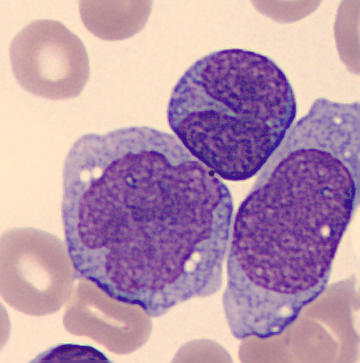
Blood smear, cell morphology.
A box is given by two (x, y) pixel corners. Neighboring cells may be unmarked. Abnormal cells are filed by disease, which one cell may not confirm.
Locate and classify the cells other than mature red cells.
Monoblast: (11, 341)-(129, 363)
Monoblast: (59, 123)-(231, 318)
Monoblast: (166, 45)-(295, 182)
Monoblast: (226, 94)-(358, 345)
4 cells are marked: monoblast (4).